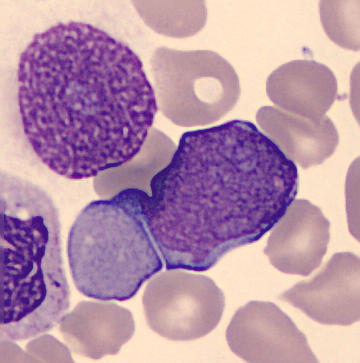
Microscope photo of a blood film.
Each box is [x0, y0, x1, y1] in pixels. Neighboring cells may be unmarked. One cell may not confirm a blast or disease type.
Lysed cell: [5, 21, 156, 179]
Myeloblast: [147, 119, 299, 271]